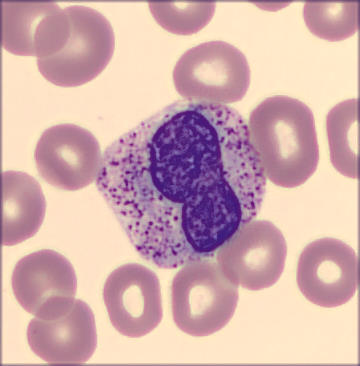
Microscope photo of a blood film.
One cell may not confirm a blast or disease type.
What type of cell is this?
The cell is a metamyelocyte.